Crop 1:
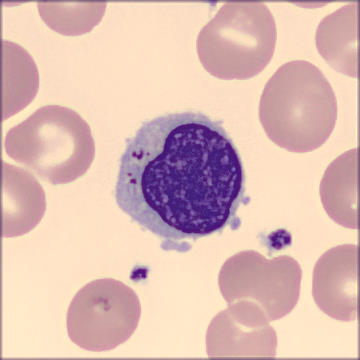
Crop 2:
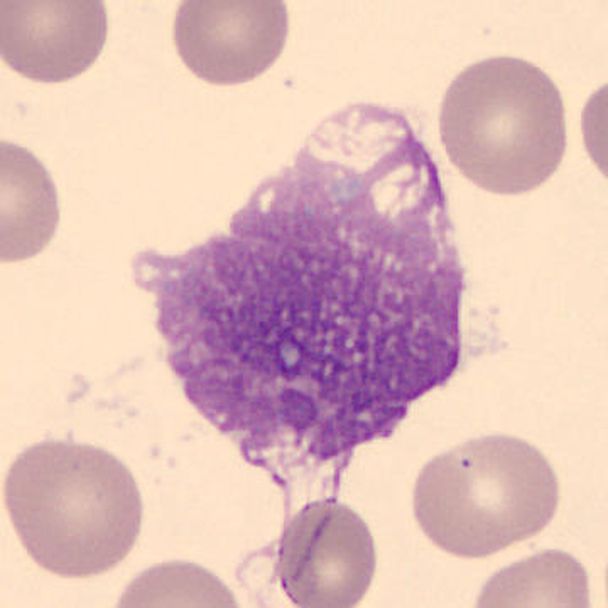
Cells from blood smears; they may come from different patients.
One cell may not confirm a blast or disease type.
Crop 1: large granular lymphocyte
Crop 2: lysed cell